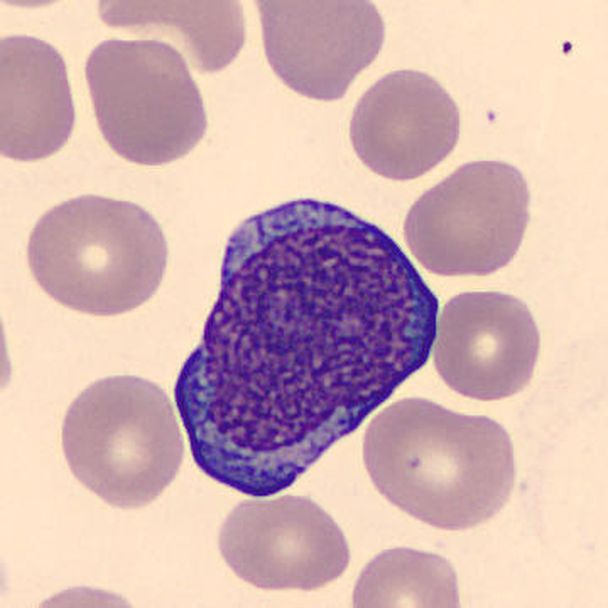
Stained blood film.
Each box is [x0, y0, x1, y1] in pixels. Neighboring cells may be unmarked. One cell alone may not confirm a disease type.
Myeloblast: [172, 195, 440, 497]